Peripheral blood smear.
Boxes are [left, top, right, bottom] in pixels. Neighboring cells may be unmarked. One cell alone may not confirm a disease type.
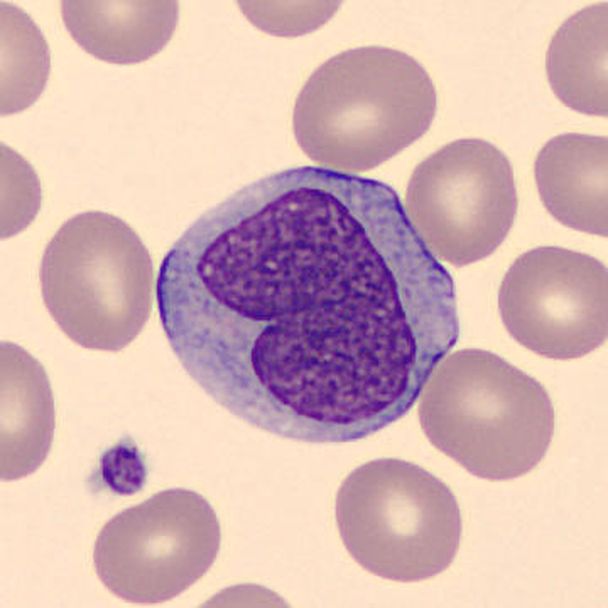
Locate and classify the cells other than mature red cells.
Monocyte: [153, 162, 460, 449]